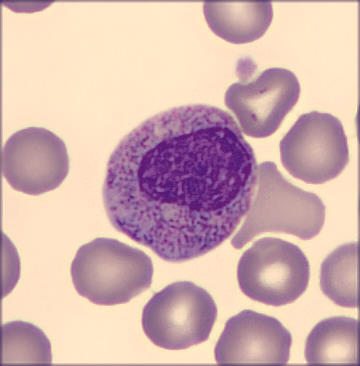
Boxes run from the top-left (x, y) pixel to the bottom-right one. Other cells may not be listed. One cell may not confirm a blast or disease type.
Blood smear, cell morphology.
(100, 104) to (257, 264): myelocyte